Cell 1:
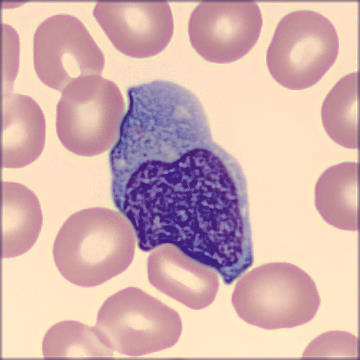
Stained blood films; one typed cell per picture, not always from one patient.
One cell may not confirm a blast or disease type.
Hyperbasophilic/activated lymphocyte.
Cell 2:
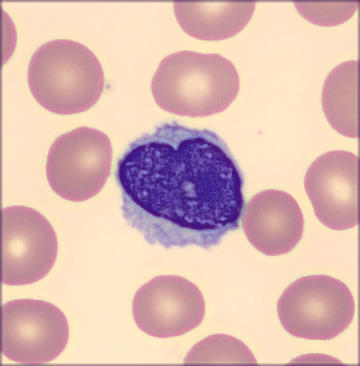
Follicular lymphoma cell.
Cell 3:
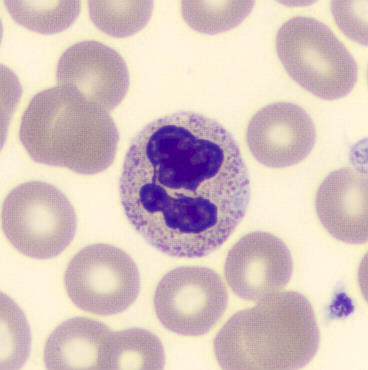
Neutrophil.
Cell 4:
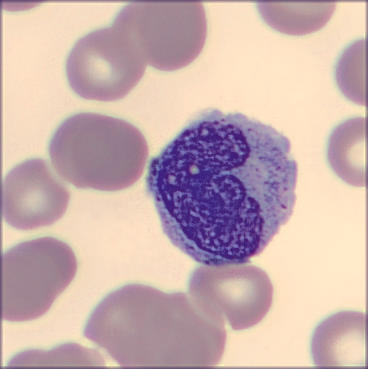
Monocyte.